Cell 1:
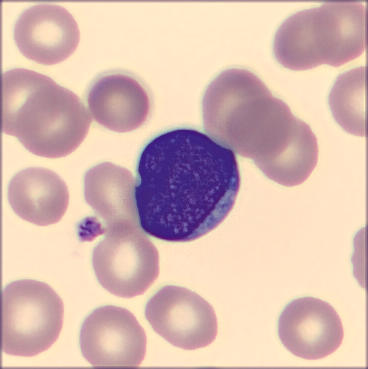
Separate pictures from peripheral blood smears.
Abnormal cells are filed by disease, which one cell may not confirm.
Lymphoblast.
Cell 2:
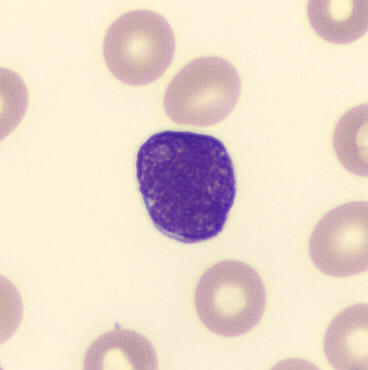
Mantle cell lymphoma cell.
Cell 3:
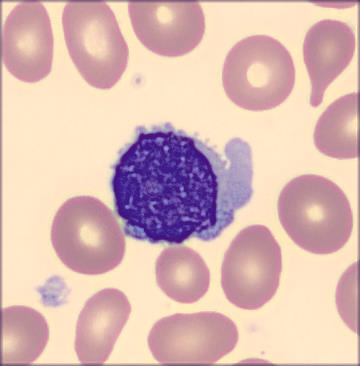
Lymphocyte.